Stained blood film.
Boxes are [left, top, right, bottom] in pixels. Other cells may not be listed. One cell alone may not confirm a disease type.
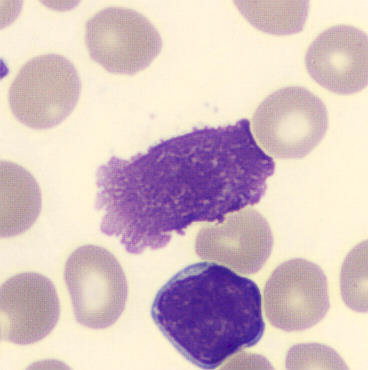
[92, 120, 275, 255]: lysed cell
[151, 267, 253, 354]: lymphocyte